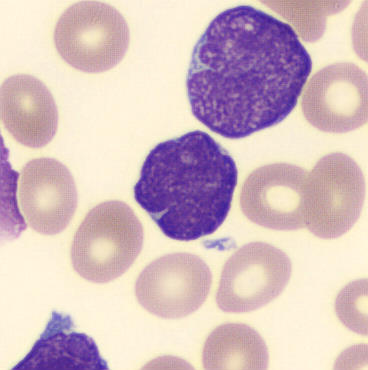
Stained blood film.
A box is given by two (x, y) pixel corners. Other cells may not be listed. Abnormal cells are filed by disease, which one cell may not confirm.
(3, 309)-(118, 369): mantle cell lymphoma cell
(133, 127)-(239, 242): mantle cell lymphoma cell
(183, 3)-(313, 140): mantle cell lymphoma cell
3 cells are marked: mantle cell lymphoma cell (3).